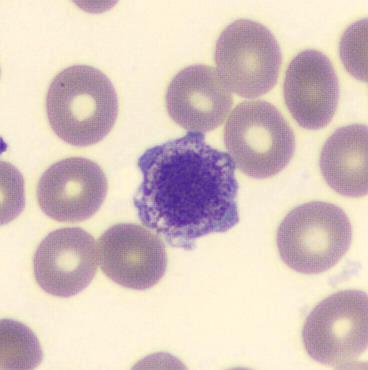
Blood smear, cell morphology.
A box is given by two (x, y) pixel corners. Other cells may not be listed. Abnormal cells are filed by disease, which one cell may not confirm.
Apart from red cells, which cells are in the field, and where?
Giant platelet: (131, 130)-(241, 249)